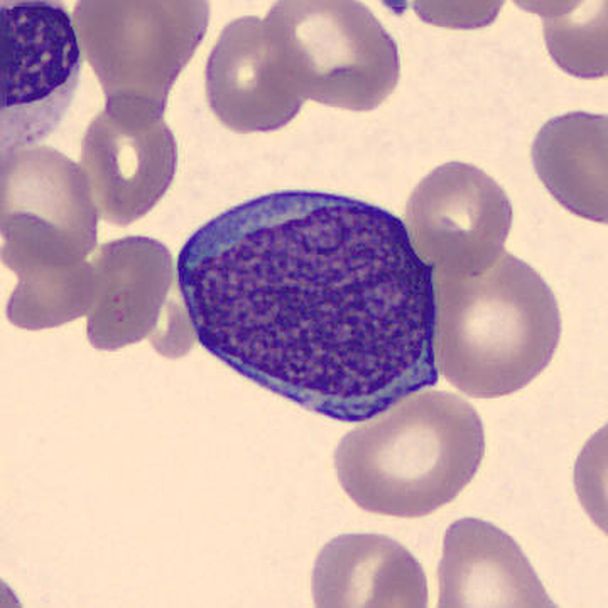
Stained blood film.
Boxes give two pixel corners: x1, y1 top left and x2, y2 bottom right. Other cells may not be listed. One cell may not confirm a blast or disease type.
Myeloblast: x1=174 y1=188 x2=438 y2=425